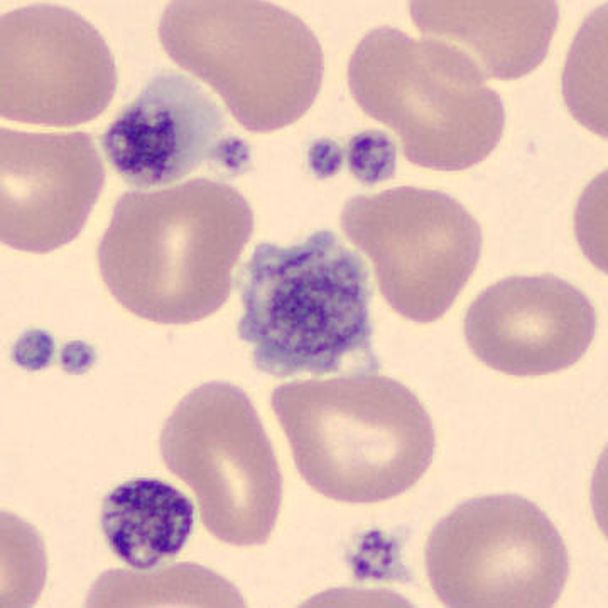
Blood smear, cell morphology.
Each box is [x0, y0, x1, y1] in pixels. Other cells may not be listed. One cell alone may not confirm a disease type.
[238, 231, 375, 379]: giant platelet